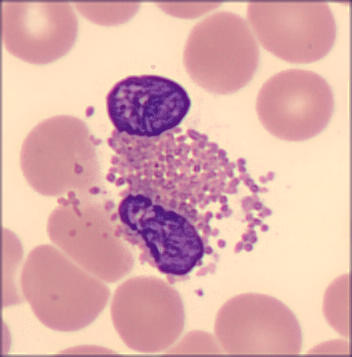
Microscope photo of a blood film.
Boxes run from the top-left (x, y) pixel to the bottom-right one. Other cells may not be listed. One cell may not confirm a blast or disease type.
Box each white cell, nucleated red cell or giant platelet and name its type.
Eosinophil: (105, 72) to (191, 141)
Eosinophil: (109, 116) to (268, 279)